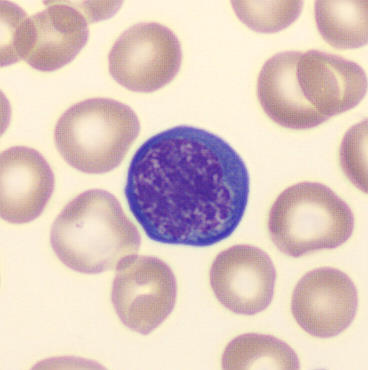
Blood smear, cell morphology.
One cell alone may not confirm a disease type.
The cell is a hyperbasophilic/activated lymphocyte.